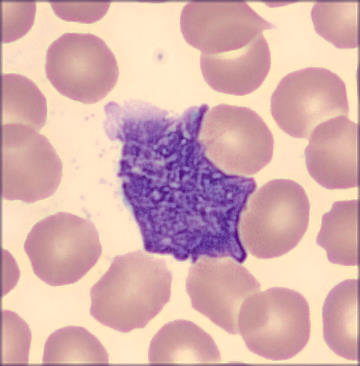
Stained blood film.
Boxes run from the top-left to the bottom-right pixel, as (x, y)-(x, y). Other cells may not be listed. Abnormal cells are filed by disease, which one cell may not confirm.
Lysed cell: (111, 102)-(255, 265)